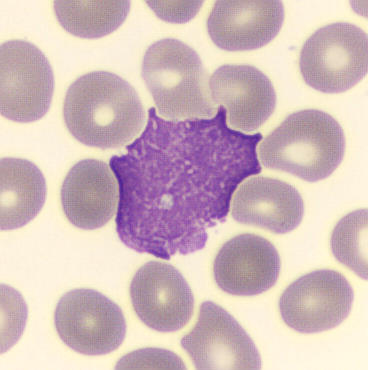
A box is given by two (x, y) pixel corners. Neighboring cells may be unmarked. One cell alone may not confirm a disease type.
Blood smear, cell morphology.
(108, 110)-(260, 261): lysed cell